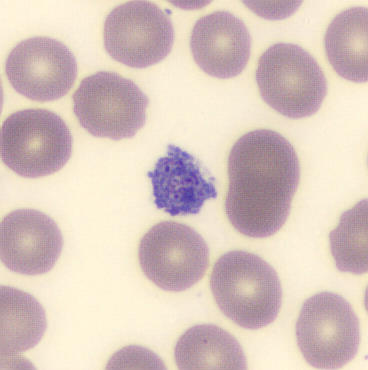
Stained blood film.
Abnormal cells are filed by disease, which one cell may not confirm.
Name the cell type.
Giant platelet.